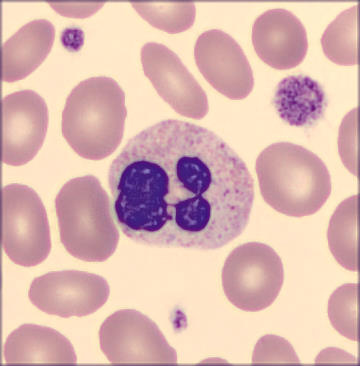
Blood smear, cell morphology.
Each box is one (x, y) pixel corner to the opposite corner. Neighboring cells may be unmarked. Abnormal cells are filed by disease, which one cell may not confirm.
Neutrophil: (107, 118) to (254, 253)